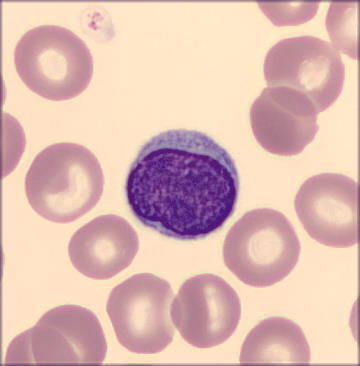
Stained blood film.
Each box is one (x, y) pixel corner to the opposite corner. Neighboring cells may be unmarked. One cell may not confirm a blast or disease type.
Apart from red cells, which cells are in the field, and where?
Lymphocyte: (124, 126) to (240, 241)